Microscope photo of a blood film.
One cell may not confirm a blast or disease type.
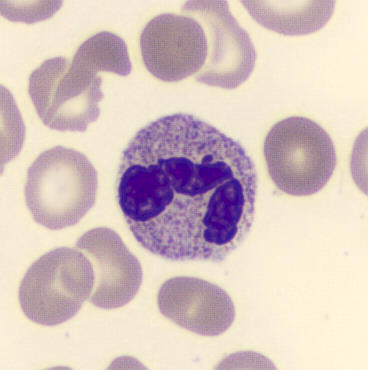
The cell is a neutrophil.